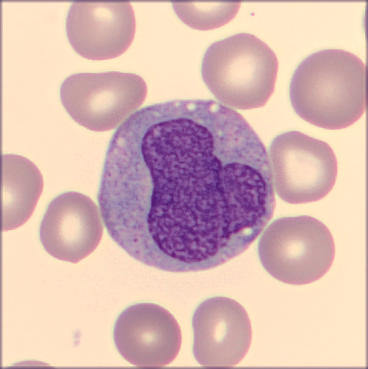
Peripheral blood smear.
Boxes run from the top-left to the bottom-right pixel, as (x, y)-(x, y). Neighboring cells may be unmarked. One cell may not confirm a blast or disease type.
Monocyte: (93, 96)-(276, 274)